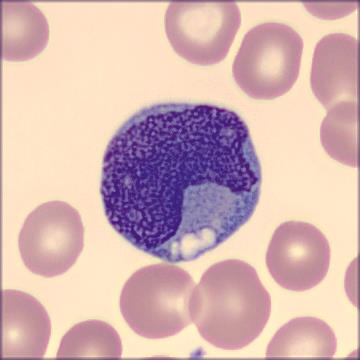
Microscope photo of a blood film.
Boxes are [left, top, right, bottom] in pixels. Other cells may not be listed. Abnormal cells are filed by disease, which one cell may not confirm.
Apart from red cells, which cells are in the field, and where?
Myeloblast: [97, 98, 265, 264]